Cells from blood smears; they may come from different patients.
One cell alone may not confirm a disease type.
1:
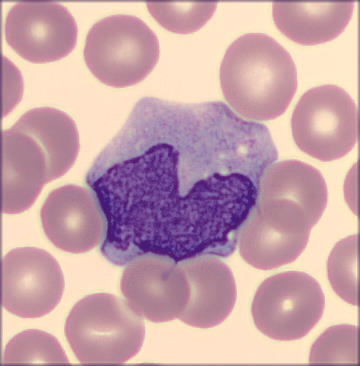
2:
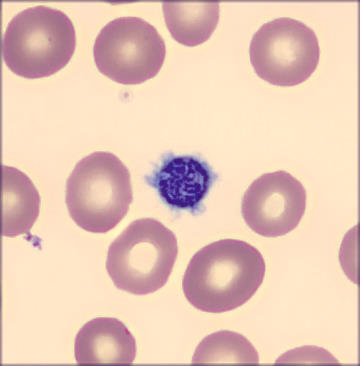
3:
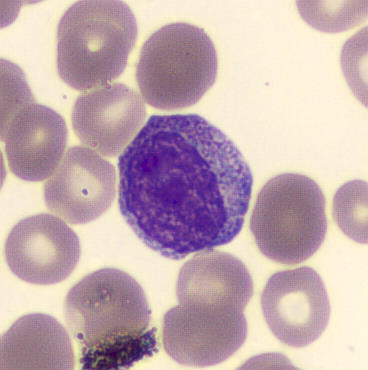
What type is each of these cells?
1: monocyte
2: giant platelet
3: promyelocyte